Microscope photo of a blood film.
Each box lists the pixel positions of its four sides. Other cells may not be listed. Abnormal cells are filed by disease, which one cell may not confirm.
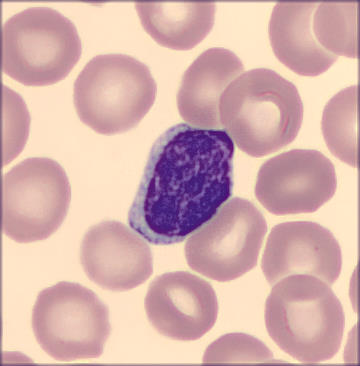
Chronic lymphocytic leukemia cell: left=128, top=121, right=235, bottom=245